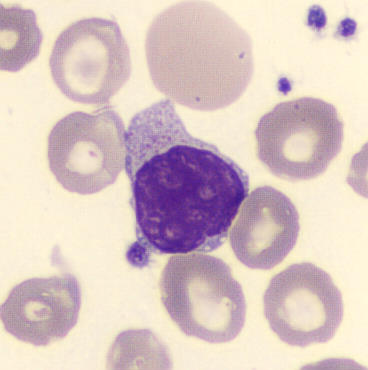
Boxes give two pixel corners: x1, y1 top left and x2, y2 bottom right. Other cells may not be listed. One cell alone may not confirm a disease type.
Blood smear, cell morphology.
Lymphocyte: x1=124 y1=99 x2=249 y2=258